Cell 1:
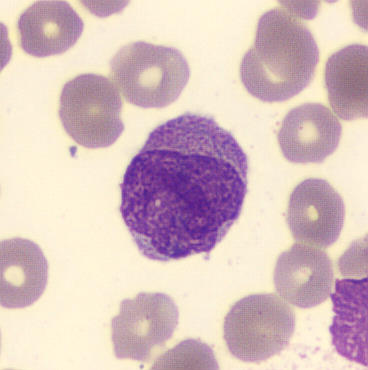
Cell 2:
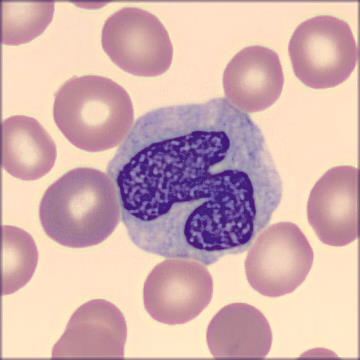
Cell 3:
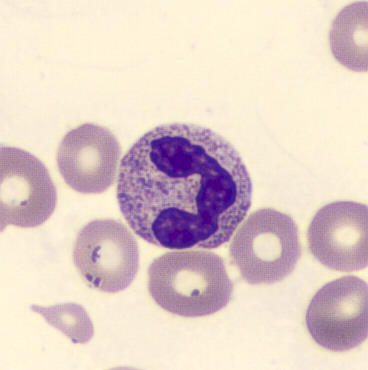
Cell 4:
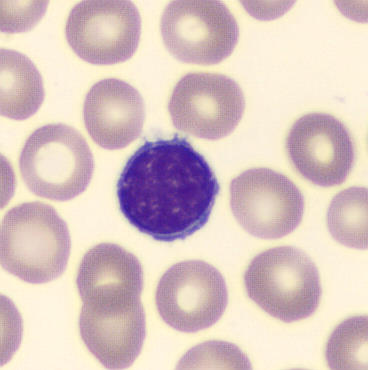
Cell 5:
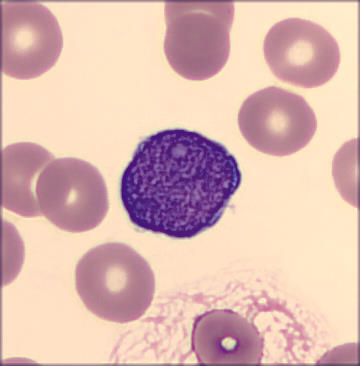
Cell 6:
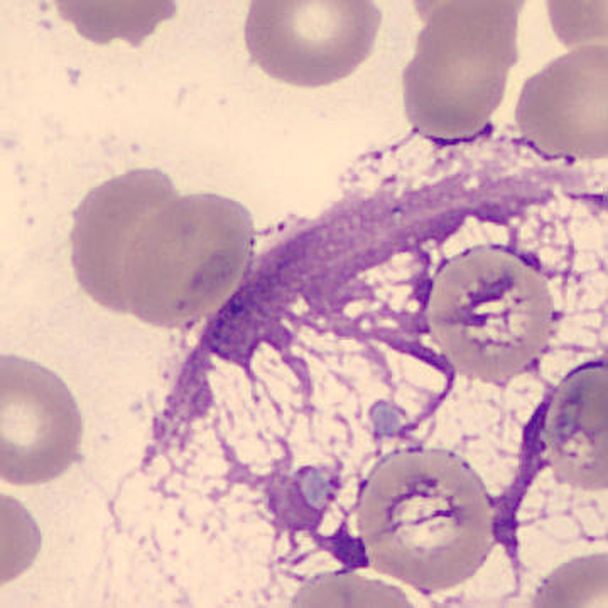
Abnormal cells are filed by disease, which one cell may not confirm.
Cells from blood smears; they may come from different patients.
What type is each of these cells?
Cell 1: acute promyelocytic leukemia (AML-M3) cell
Cell 2: monocyte
Cell 3: neutrophil
Cell 4: marginal zone lymphoma cell
Cell 5: lymphoblast
Cell 6: lysed cell